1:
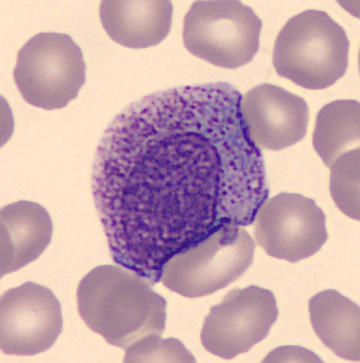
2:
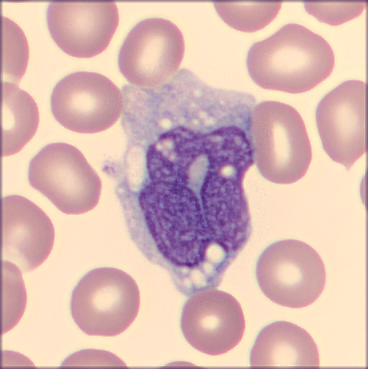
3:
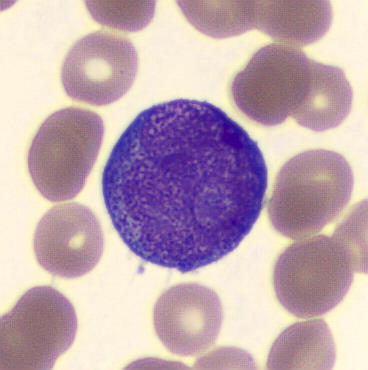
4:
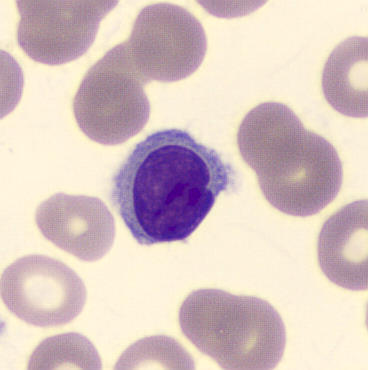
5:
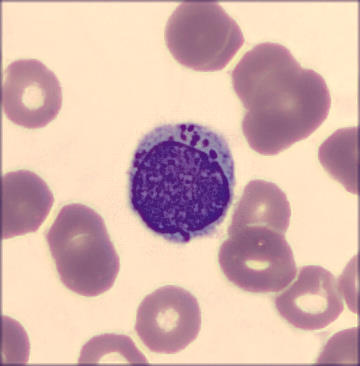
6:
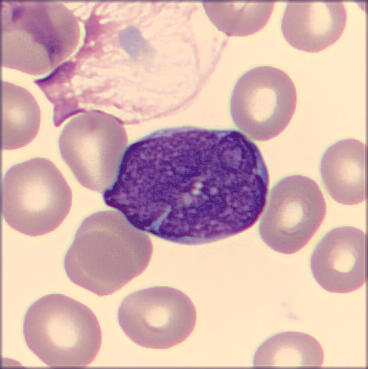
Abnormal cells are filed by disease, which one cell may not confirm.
Stained blood films; one typed cell per picture, not always from one patient.
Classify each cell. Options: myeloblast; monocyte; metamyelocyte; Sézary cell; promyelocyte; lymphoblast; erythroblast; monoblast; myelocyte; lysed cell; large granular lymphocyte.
1: promyelocyte
2: monocyte
3: monoblast
4: Sézary cell
5: large granular lymphocyte
6: lymphoblast